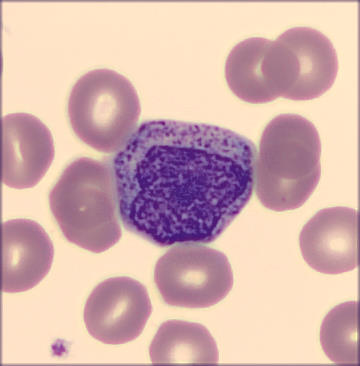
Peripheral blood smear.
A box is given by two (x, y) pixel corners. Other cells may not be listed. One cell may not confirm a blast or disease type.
Myelocyte: (109, 116)-(257, 247)